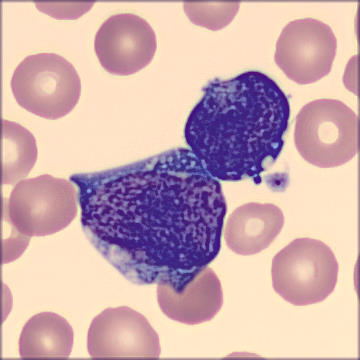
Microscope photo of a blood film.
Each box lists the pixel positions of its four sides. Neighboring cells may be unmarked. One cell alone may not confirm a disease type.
Lymphoblast: left=71, top=147, right=230, bottom=288
Lymphoblast: left=189, top=57, right=286, bottom=183